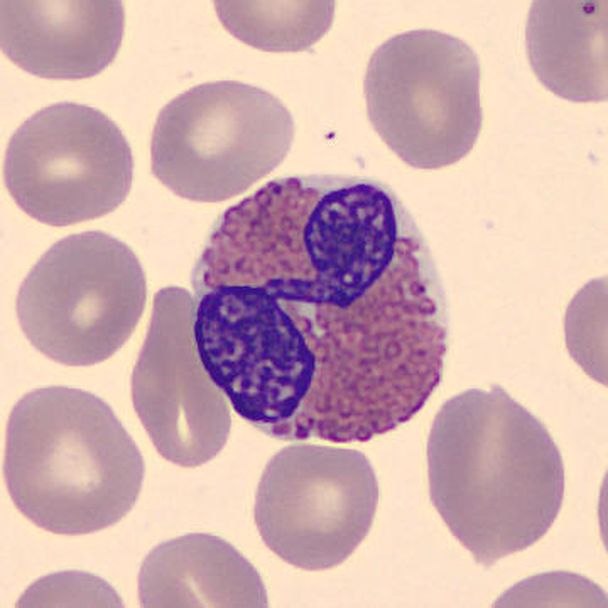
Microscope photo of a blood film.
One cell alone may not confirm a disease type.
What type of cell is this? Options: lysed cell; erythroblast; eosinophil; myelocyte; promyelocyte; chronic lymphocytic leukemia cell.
This is an eosinophil.